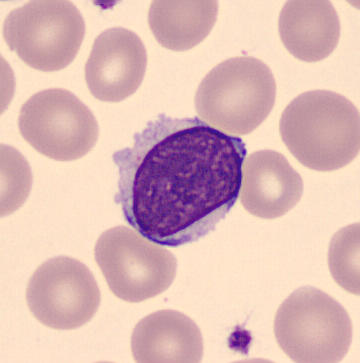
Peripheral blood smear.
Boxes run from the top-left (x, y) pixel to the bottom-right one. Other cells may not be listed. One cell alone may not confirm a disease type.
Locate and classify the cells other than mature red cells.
Marginal zone lymphoma cell: (113, 111) to (246, 249)